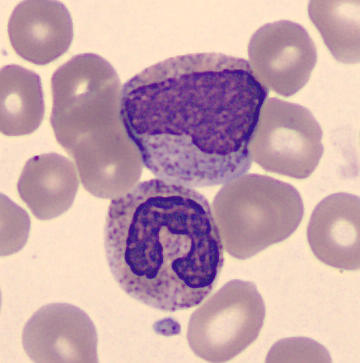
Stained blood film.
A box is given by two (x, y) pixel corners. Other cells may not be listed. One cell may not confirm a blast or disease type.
(116, 48)-(267, 187): metamyelocyte